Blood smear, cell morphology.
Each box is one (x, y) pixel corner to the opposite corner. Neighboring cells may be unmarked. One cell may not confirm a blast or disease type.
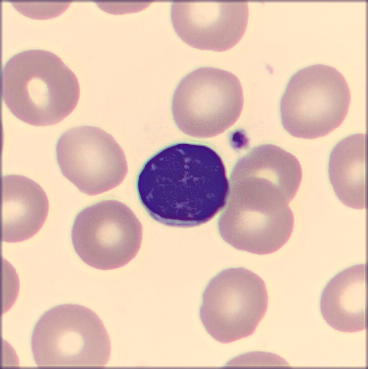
(135, 139) to (229, 229): chronic lymphocytic leukemia cell